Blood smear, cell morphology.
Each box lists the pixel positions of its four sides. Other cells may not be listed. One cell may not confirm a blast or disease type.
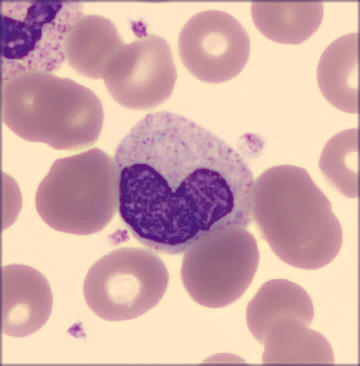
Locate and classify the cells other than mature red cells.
Neutrophil: left=1, top=0, right=80, bottom=84
Metamyelocyte: left=112, top=109, right=254, bottom=256